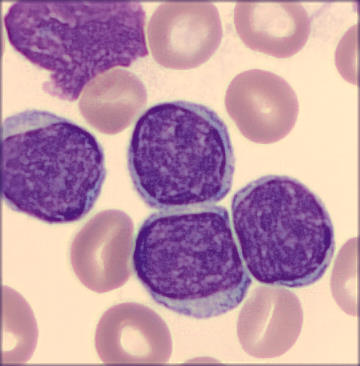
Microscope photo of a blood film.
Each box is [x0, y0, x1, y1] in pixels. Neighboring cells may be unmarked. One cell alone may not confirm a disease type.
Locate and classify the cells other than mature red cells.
5 cells are marked: chronic lymphocytic leukemia cell (5).
Chronic lymphocytic leukemia cell: [0, 107, 108, 226]
Chronic lymphocytic leukemia cell: [3, 0, 136, 76]
Chronic lymphocytic leukemia cell: [125, 99, 237, 210]
Chronic lymphocytic leukemia cell: [131, 203, 246, 319]
Chronic lymphocytic leukemia cell: [230, 173, 333, 287]